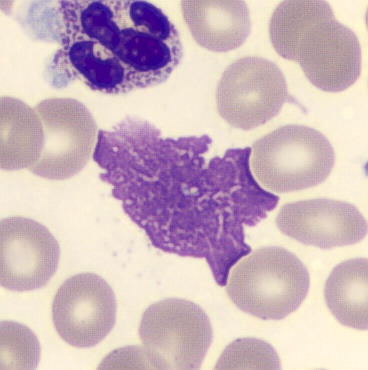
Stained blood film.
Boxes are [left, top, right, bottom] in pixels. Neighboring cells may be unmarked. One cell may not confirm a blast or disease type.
[93, 118, 273, 288]: lysed cell